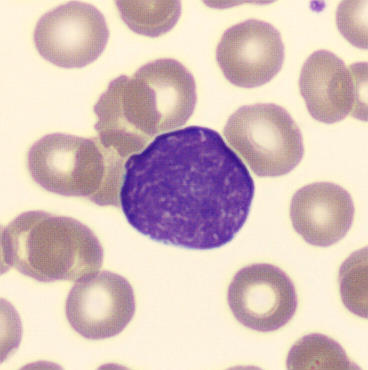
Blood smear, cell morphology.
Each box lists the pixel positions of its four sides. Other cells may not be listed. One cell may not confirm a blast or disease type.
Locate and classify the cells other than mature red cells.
Mantle cell lymphoma cell: left=119, top=122, right=258, bottom=254